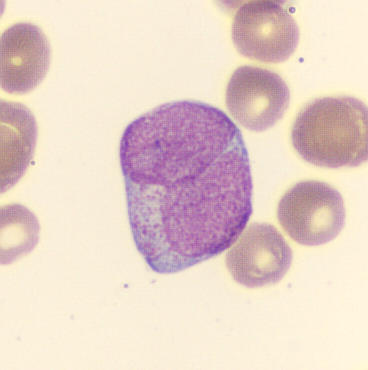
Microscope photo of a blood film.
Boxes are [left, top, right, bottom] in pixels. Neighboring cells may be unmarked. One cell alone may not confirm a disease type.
[115, 99, 257, 276]: acute promyelocytic leukemia (AML-M3) cell